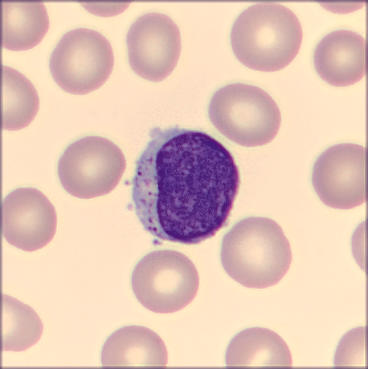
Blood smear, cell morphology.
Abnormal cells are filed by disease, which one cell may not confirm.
This is a large granular lymphocyte.